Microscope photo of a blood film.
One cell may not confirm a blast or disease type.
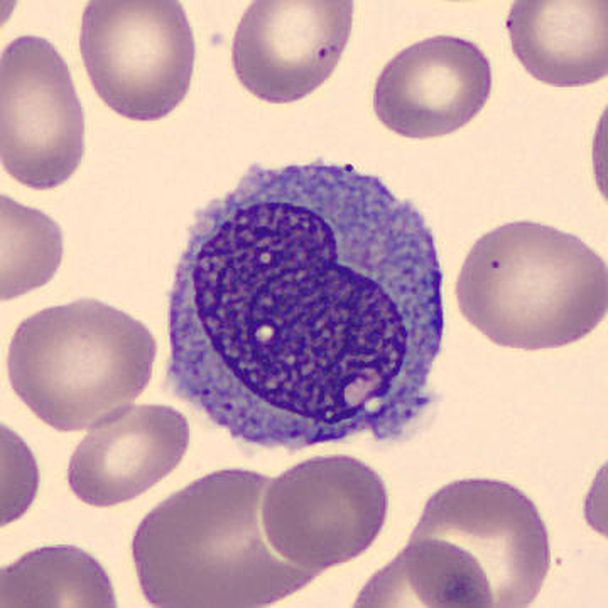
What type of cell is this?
Monocyte.